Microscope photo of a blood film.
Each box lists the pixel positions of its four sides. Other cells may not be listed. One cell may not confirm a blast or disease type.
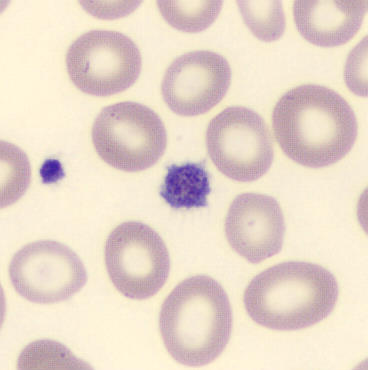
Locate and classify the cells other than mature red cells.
Giant platelet: left=146, top=145, right=221, bottom=212